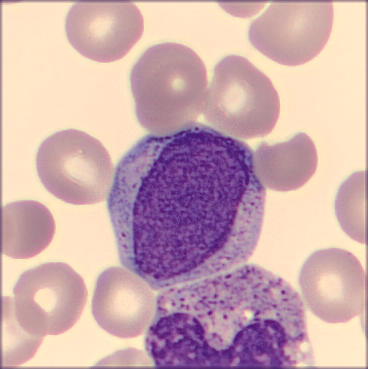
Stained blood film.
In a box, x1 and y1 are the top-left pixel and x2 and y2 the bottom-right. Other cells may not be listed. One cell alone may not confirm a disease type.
Myeloblast: x1=105 y1=122 x2=266 y2=289
Neutrophil: x1=156 y1=273 x2=318 y2=369